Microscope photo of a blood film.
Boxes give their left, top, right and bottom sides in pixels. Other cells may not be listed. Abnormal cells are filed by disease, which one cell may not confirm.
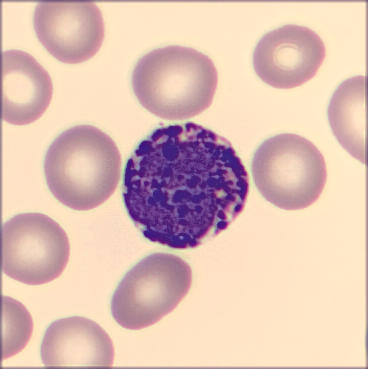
Basophil: left=120, top=120, right=249, bottom=250